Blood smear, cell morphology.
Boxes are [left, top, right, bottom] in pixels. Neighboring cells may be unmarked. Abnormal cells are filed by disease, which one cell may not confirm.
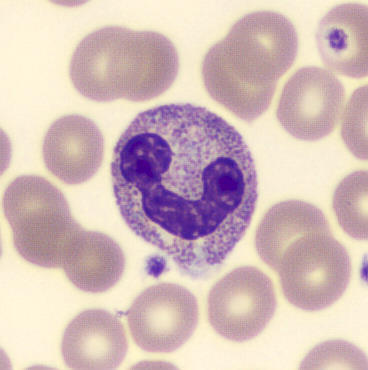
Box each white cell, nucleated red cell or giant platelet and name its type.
Neutrophil: [108, 100, 261, 280]